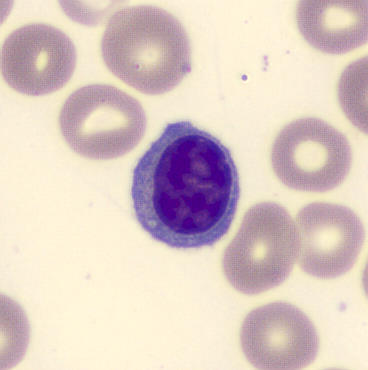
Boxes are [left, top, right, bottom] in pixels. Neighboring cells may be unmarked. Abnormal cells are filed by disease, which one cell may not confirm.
Blood smear, cell morphology.
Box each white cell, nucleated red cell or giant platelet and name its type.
Lymphocyte: [129, 117, 243, 251]